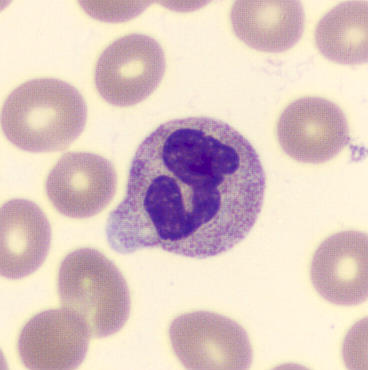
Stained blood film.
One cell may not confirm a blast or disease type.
Neutrophil.